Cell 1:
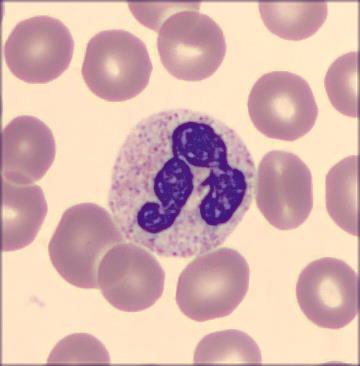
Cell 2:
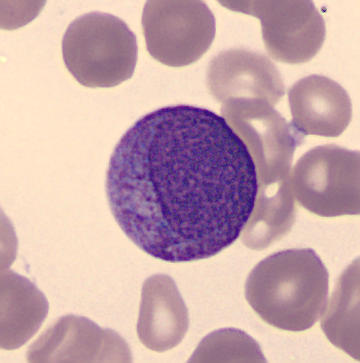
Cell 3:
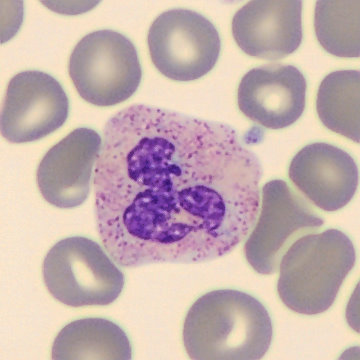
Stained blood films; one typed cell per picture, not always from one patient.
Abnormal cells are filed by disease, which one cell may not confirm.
Cell 1: neutrophil
Cell 2: promyelocyte
Cell 3: neutrophil